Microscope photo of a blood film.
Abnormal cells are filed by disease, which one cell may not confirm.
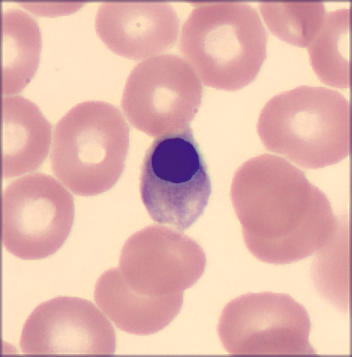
This is an erythroblast.